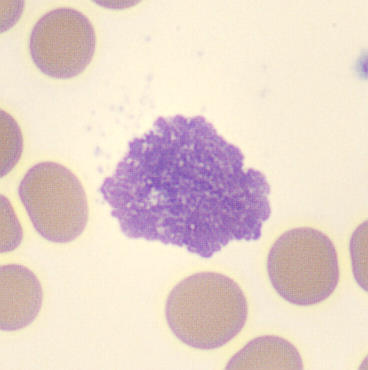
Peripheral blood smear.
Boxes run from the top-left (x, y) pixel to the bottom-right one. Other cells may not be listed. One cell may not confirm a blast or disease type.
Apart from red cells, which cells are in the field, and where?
Lysed cell: (99, 109) to (272, 258)